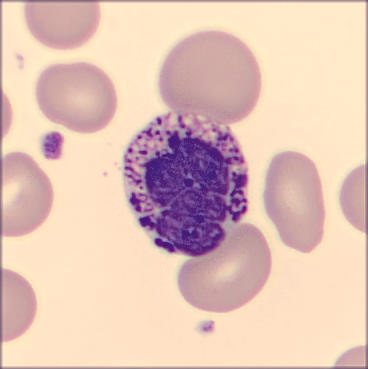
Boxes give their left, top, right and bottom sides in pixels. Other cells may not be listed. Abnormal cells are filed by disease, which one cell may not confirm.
Stained blood film.
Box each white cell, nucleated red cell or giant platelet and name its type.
Basophil: left=119, top=106, right=250, bottom=257